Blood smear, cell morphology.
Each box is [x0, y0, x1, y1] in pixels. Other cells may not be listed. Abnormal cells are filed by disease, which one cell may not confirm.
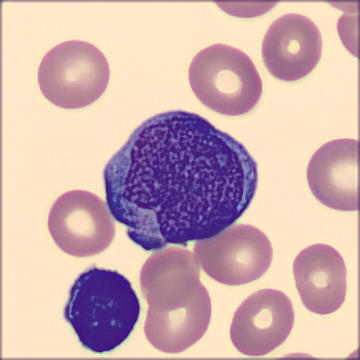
[45, 275, 140, 339]: lymphocyte
[102, 107, 259, 250]: acute promyelocytic leukemia (AML-M3) cell